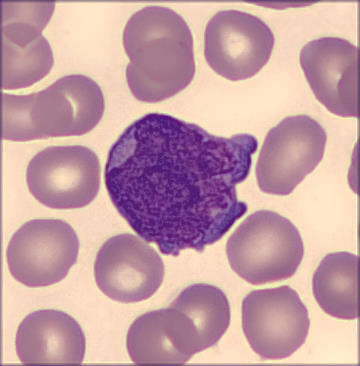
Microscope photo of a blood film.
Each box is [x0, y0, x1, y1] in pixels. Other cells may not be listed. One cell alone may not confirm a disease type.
[101, 110, 254, 256]: acute promyelocytic leukemia (AML-M3) cell